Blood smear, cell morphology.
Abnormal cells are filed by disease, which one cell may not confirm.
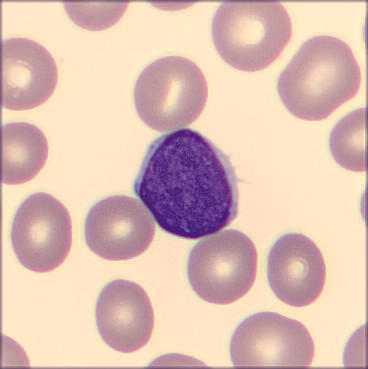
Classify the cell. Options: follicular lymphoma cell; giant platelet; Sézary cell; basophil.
Follicular lymphoma cell.